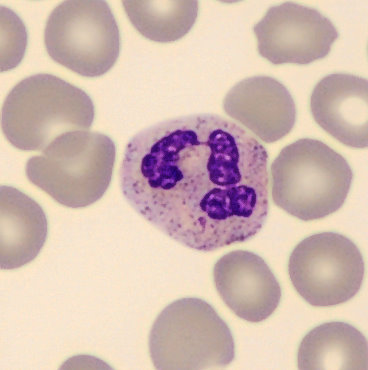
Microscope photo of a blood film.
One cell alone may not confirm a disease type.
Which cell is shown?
Neutrophil.